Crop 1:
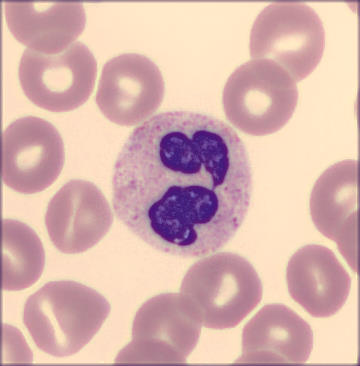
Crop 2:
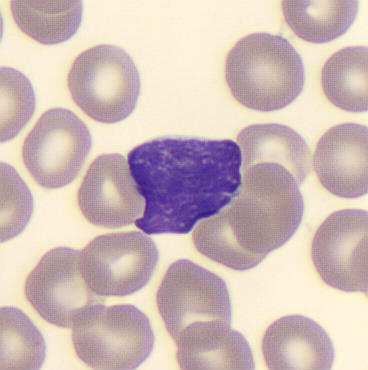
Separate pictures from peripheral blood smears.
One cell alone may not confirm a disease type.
Crop 1: neutrophil
Crop 2: follicular lymphoma cell